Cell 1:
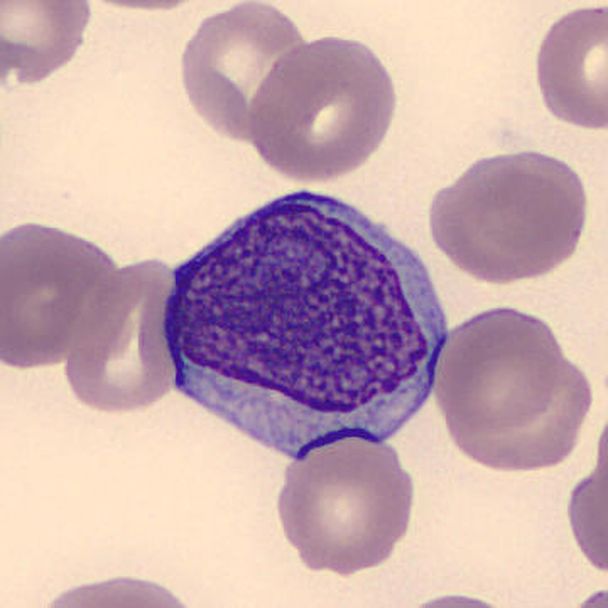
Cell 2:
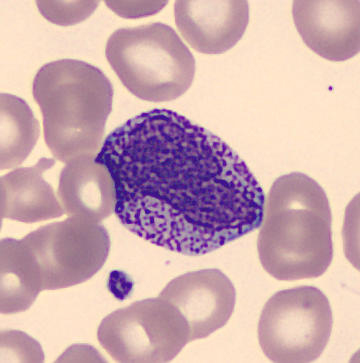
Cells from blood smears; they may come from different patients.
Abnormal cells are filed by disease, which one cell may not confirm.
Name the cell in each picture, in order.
Cell 1: monoblast
Cell 2: metamyelocyte